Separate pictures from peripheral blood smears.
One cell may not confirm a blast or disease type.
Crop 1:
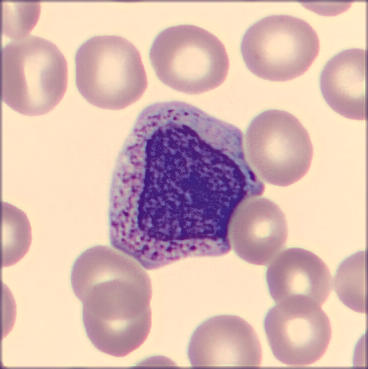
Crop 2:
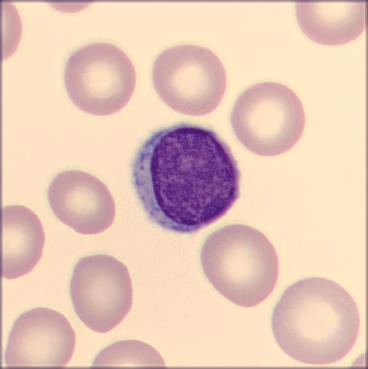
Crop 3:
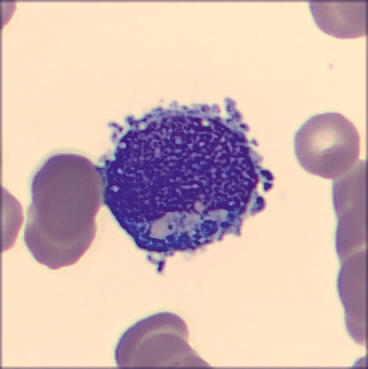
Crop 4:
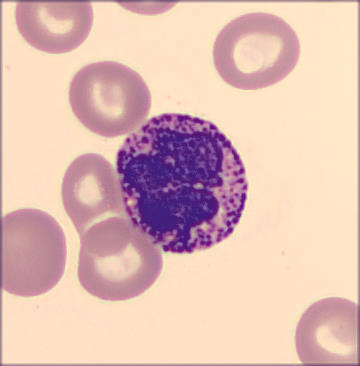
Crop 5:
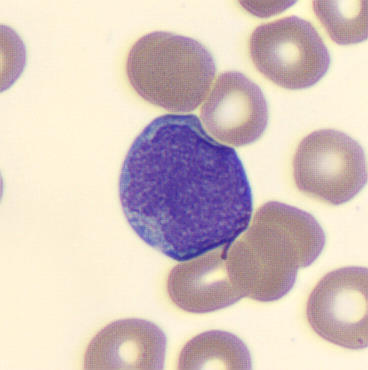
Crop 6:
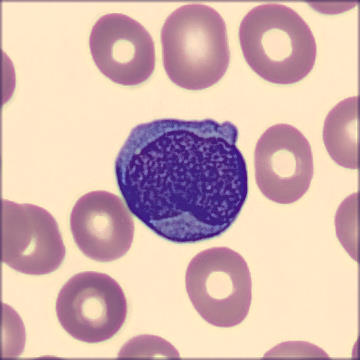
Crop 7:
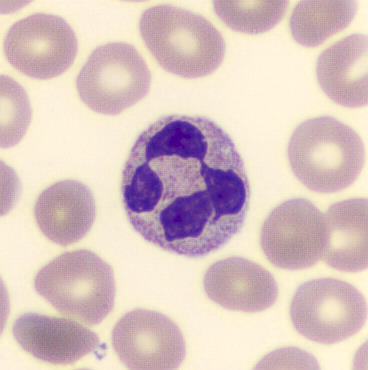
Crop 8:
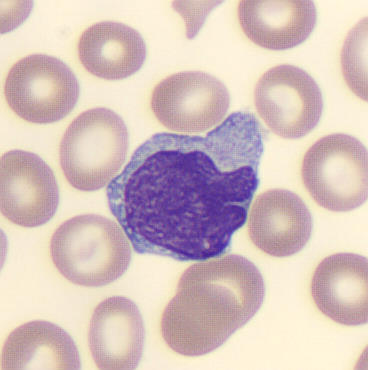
Crop 1: myelocyte
Crop 2: marginal zone lymphoma cell
Crop 3: lymphoblast
Crop 4: basophil
Crop 5: myeloblast
Crop 6: acute promyelocytic leukemia (AML-M3) cell
Crop 7: neutrophil
Crop 8: hyperbasophilic/activated lymphocyte